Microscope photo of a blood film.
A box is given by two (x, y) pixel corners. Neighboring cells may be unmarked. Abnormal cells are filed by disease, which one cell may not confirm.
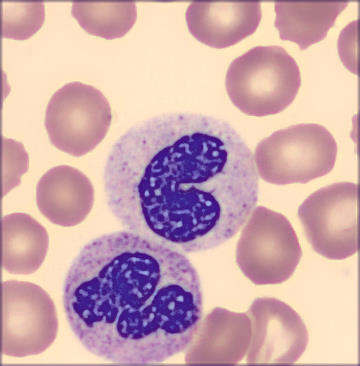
(60, 228)-(204, 365): neutrophil
(102, 107)-(258, 254): neutrophil